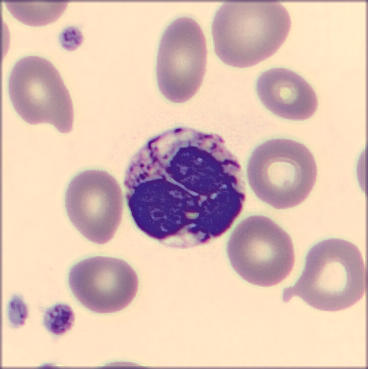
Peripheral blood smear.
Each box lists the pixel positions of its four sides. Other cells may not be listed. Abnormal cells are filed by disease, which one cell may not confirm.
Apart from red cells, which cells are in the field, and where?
Basophil: left=122, top=125, right=245, bottom=250